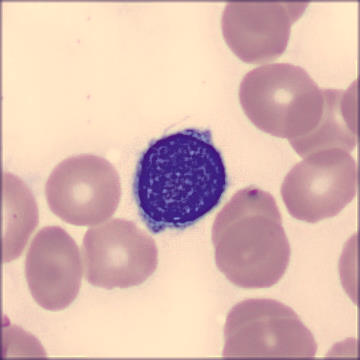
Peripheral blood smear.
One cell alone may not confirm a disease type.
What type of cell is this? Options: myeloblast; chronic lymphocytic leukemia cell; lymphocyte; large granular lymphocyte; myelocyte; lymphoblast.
Lymphocyte.